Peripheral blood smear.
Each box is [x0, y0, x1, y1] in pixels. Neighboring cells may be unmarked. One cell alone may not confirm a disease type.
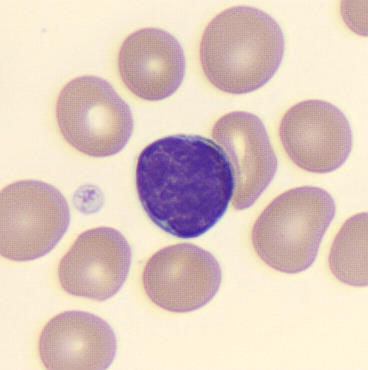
[132, 131, 237, 240]: chronic lymphocytic leukemia cell